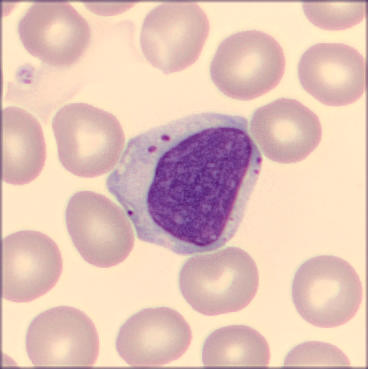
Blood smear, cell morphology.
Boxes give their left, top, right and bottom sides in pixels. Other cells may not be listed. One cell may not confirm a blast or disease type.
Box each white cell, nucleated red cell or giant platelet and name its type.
Large granular lymphocyte: left=107, top=108, right=262, bottom=256